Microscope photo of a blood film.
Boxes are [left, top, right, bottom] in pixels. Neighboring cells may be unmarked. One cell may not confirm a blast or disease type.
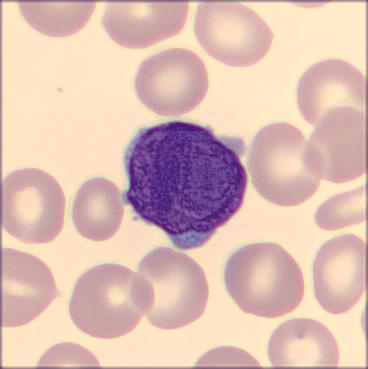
[121, 118, 248, 248]: Sézary cell